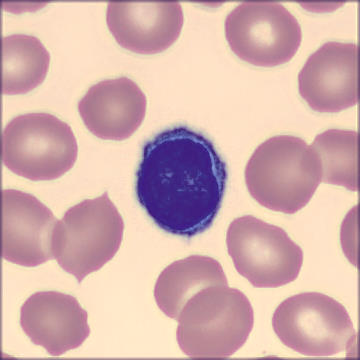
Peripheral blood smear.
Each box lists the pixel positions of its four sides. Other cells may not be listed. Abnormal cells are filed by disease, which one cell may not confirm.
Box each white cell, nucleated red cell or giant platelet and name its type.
Chronic lymphocytic leukemia cell: left=133, top=122, right=229, bottom=237